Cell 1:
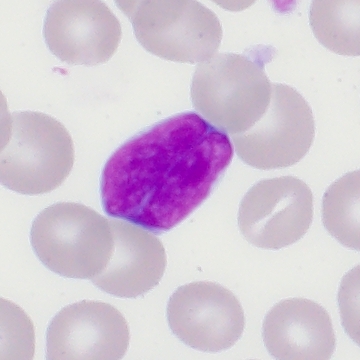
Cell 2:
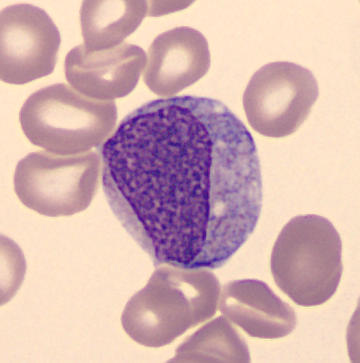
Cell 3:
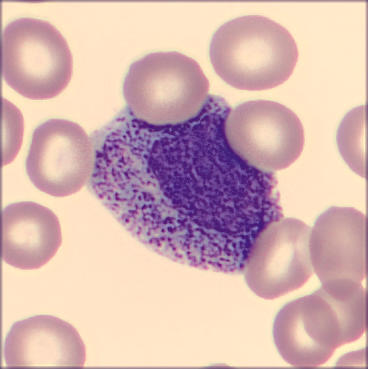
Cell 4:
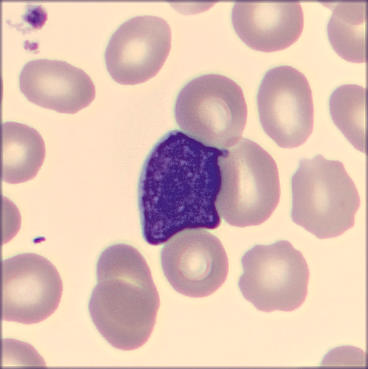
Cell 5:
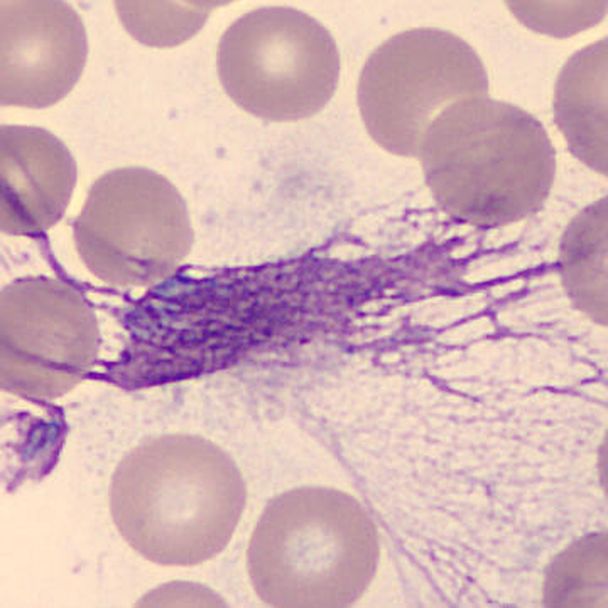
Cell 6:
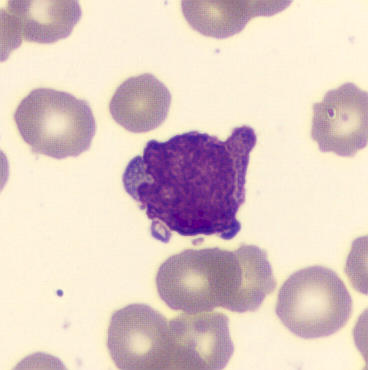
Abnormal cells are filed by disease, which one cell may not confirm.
Separate pictures from peripheral blood smears.
Cell 1: follicular lymphoma cell
Cell 2: myelocyte
Cell 3: myelocyte
Cell 4: chronic lymphocytic leukemia cell
Cell 5: lysed cell
Cell 6: acute promyelocytic leukemia (AML-M3) cell